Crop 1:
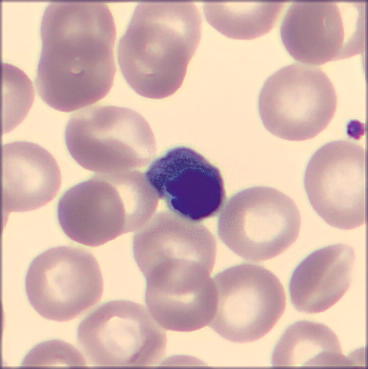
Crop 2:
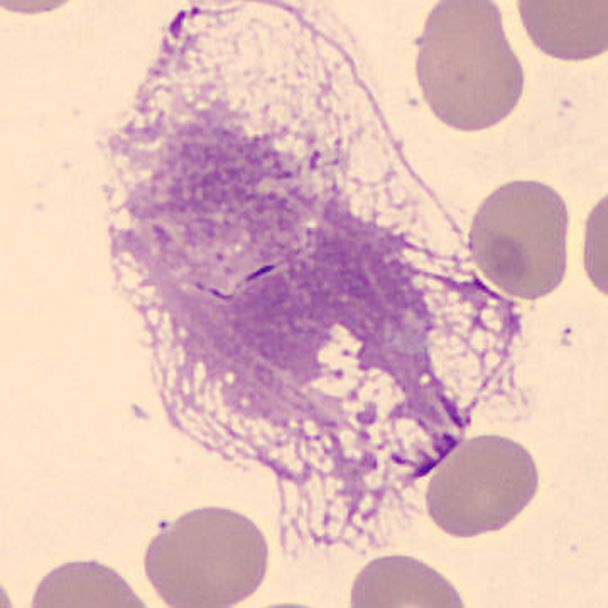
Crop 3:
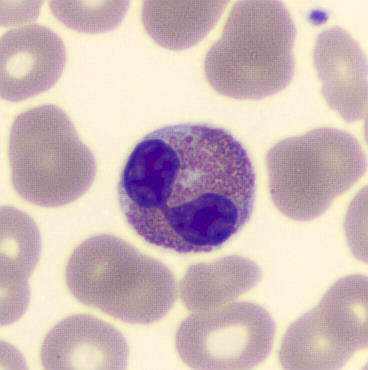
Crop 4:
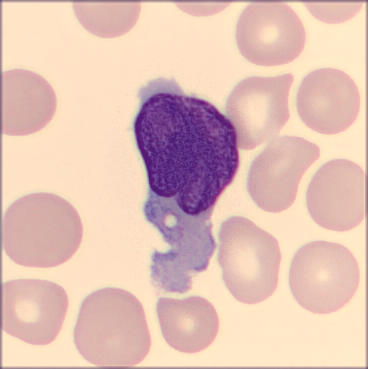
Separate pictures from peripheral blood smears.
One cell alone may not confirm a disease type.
Crop 1: erythroblast
Crop 2: lysed cell
Crop 3: eosinophil
Crop 4: Sézary cell